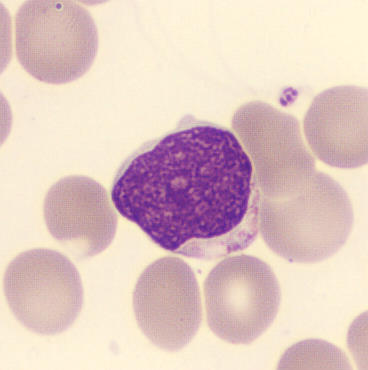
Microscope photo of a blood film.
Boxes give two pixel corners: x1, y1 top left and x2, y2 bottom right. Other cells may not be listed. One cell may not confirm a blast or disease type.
Myeloblast: x1=109 y1=116 x2=260 y2=259